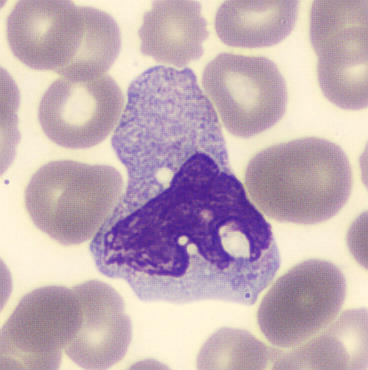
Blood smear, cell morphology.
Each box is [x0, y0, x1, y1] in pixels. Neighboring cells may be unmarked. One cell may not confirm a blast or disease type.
Monocyte: [92, 61, 273, 308]